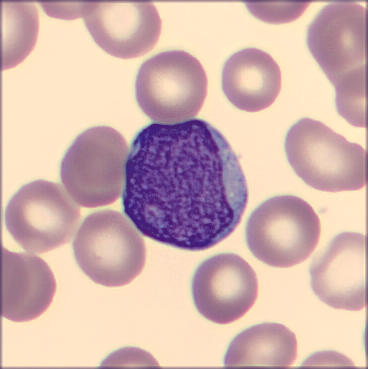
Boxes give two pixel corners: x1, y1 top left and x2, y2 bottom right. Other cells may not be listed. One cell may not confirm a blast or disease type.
Peripheral blood smear.
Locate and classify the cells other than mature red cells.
Myeloblast: x1=122 y1=115 x2=249 y2=252